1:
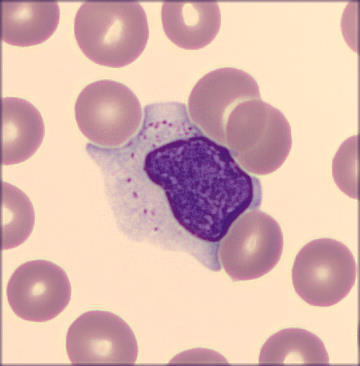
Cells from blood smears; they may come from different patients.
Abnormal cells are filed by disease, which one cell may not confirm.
Large granular lymphocyte.
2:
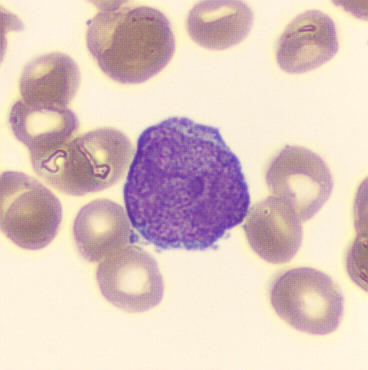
Acute promyelocytic leukemia (AML-M3) cell.